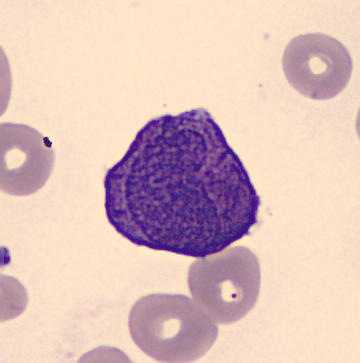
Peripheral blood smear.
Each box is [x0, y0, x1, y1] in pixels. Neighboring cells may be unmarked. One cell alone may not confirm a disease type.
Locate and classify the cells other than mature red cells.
Acute promyelocytic leukemia (AML-M3) cell: [101, 107, 261, 258]